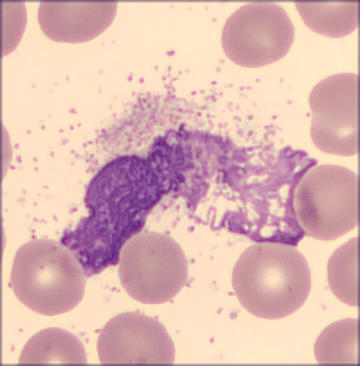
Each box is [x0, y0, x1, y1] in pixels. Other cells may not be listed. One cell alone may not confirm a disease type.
Stained blood film.
[31, 56, 322, 281]: lysed cell